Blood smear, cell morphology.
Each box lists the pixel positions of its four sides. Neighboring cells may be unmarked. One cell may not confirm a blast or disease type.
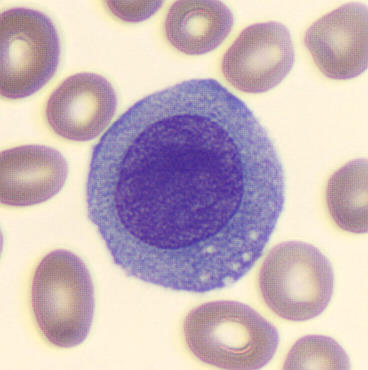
Monoblast: left=82, top=72, right=287, bottom=297